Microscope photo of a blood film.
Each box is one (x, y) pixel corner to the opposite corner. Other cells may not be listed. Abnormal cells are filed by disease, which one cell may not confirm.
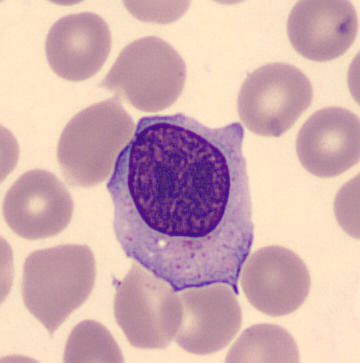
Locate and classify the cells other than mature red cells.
Large granular lymphocyte: (98, 111) to (246, 289)